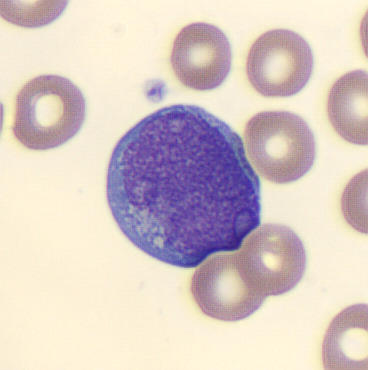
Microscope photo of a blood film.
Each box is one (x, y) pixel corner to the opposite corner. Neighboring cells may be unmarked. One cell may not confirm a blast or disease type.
Myeloblast: (102, 102) to (263, 270)